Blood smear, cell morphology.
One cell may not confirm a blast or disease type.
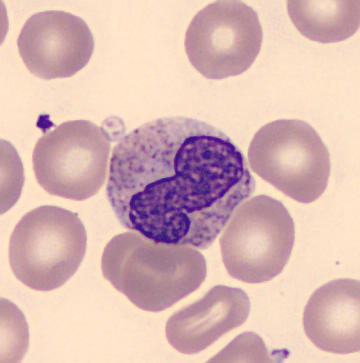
The cell is a metamyelocyte.